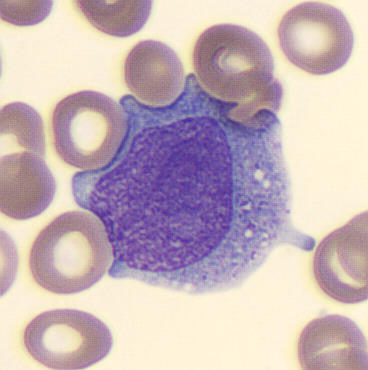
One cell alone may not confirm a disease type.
Stained blood film.
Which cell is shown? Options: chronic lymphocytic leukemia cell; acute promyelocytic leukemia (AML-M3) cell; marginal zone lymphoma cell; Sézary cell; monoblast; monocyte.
The cell is a monoblast.